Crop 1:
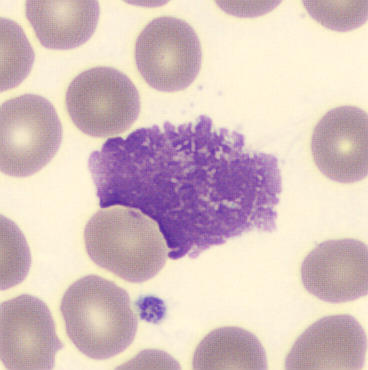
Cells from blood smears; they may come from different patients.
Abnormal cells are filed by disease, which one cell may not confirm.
Lysed cell.
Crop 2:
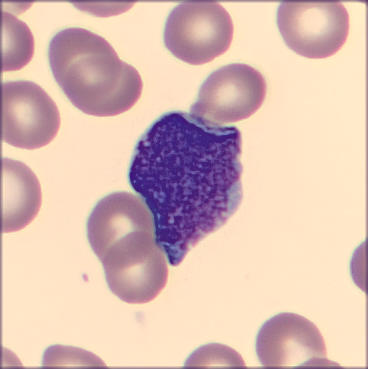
Undifferentiated blast.
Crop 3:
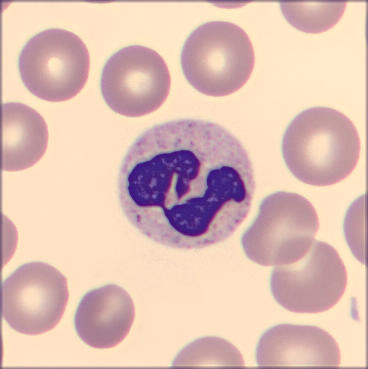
Neutrophil.
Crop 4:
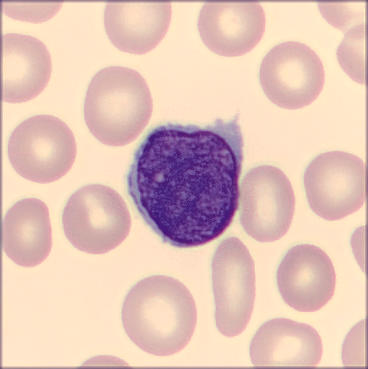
Sézary cell.